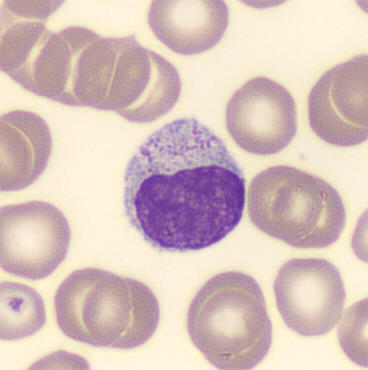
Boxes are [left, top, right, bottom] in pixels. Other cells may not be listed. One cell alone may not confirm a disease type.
Blood smear, cell morphology.
[121, 116, 250, 259]: large granular lymphocyte